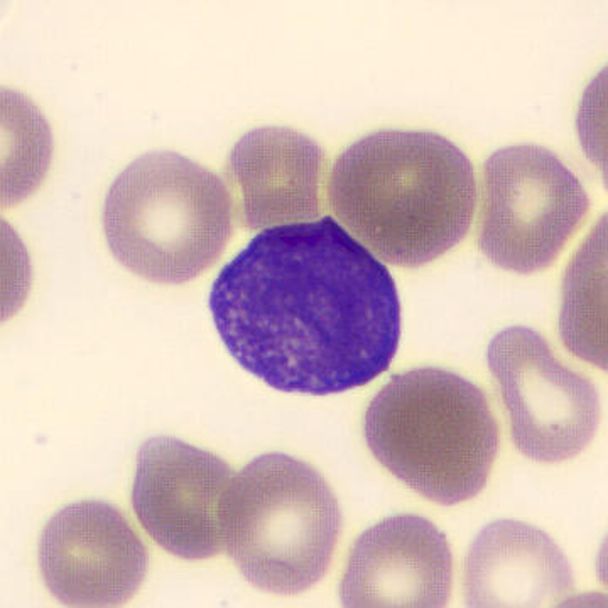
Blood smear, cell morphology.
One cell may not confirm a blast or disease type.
This is an undifferentiated blast.